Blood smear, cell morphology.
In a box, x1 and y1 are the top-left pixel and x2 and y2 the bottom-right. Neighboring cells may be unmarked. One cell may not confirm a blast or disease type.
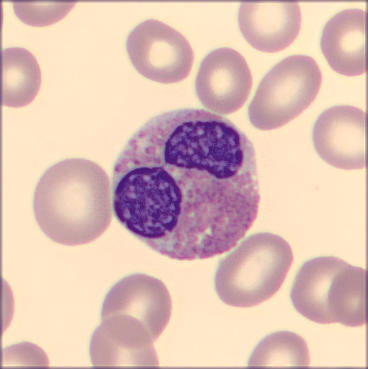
x1=110 y1=105 x2=261 y2=261: eosinophil